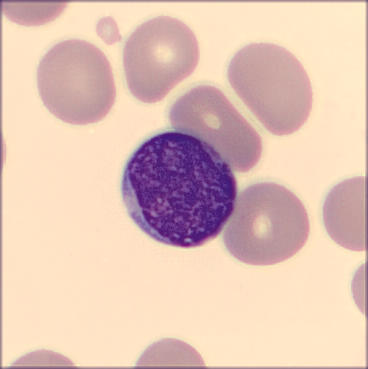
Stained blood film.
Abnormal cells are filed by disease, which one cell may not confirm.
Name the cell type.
Lymphoblast.